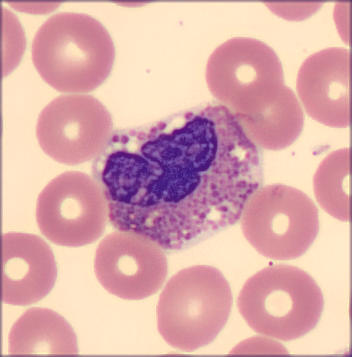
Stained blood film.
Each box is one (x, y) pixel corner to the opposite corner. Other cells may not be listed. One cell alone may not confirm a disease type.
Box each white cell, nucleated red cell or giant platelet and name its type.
Eosinophil: (96, 102) to (264, 251)